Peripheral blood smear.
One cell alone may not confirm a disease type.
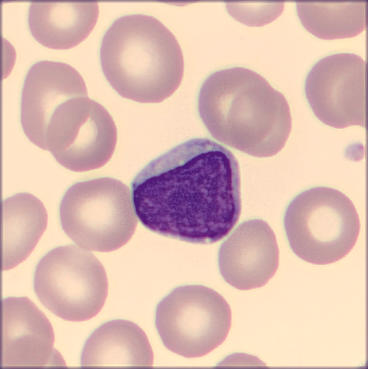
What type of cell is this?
This is a lymphocyte.